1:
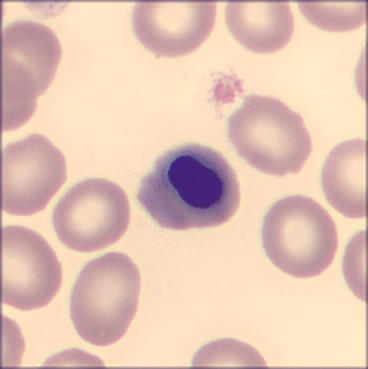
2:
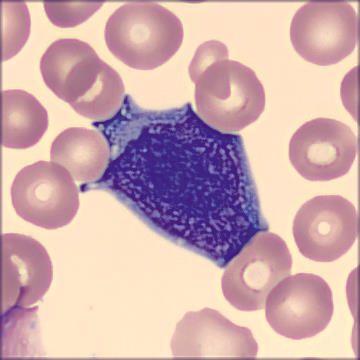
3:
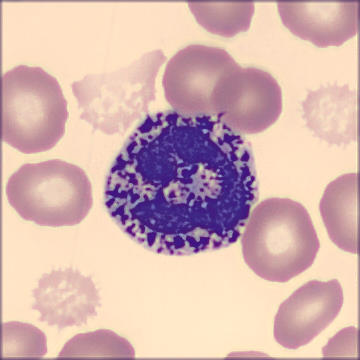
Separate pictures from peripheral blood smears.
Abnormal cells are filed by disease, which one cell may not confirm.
1: erythroblast
2: lymphoblast
3: basophil